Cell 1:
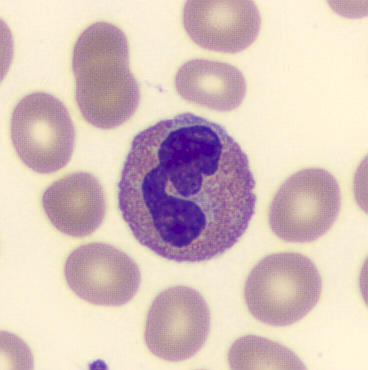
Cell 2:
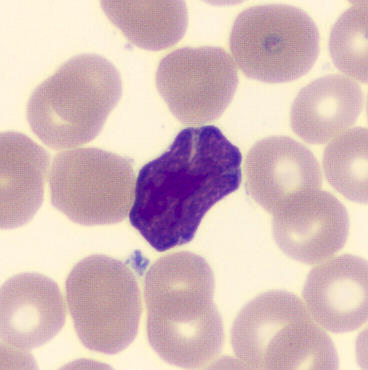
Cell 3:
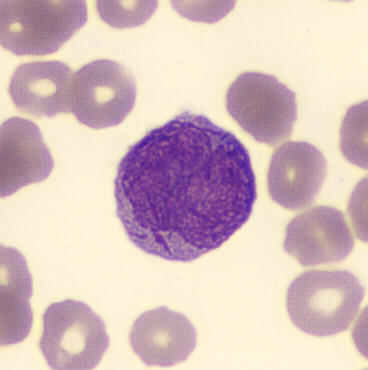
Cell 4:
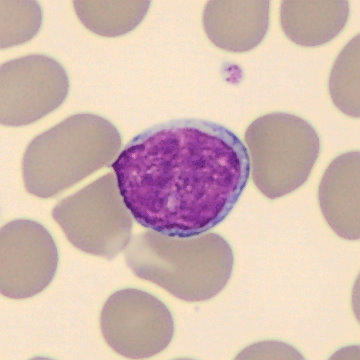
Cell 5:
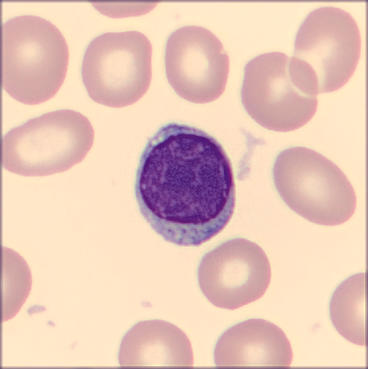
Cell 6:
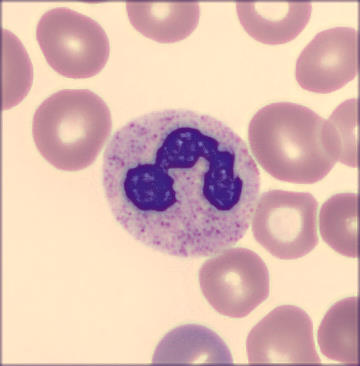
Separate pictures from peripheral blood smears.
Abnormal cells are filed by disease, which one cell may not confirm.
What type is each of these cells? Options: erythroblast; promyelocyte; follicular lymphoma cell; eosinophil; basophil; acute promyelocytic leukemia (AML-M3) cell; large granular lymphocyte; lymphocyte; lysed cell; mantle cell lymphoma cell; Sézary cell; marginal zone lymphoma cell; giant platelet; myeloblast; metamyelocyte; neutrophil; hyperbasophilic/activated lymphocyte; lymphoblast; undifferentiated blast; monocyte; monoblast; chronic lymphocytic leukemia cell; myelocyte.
Cell 1: eosinophil
Cell 2: follicular lymphoma cell
Cell 3: acute promyelocytic leukemia (AML-M3) cell
Cell 4: chronic lymphocytic leukemia cell
Cell 5: lymphocyte
Cell 6: neutrophil